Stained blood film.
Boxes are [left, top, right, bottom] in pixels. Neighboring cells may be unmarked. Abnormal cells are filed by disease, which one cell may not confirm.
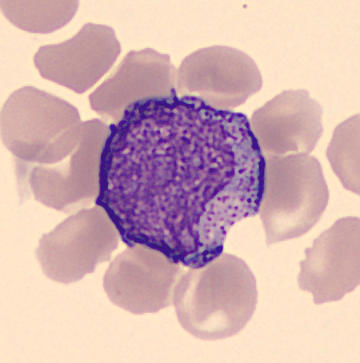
Promyelocyte: [94, 90, 267, 269]